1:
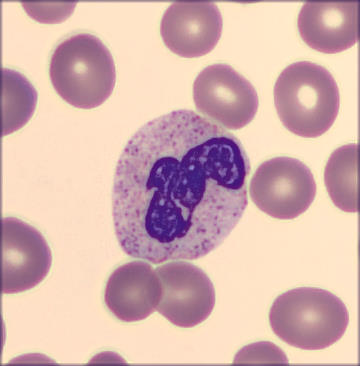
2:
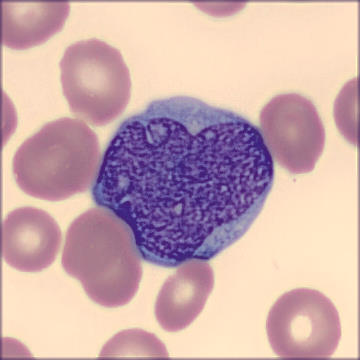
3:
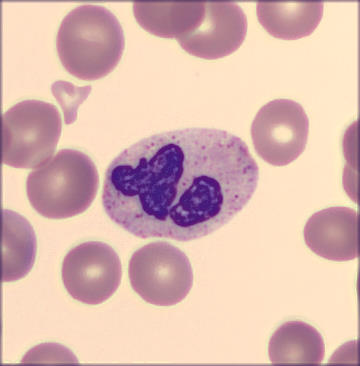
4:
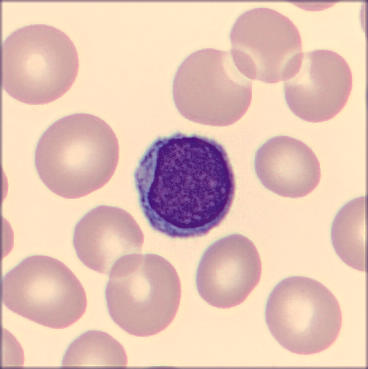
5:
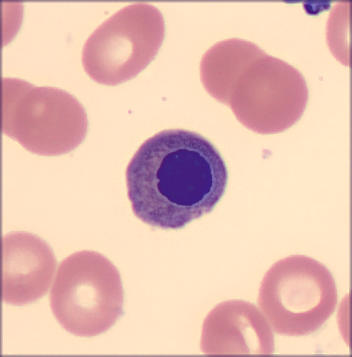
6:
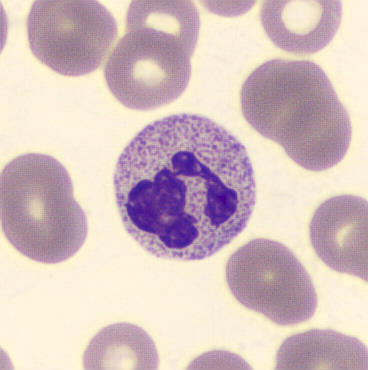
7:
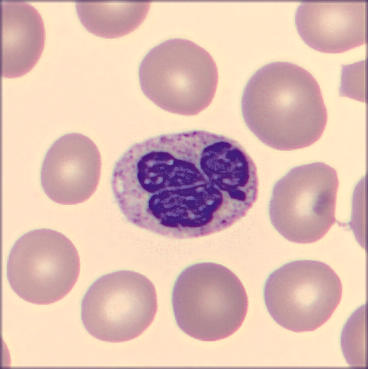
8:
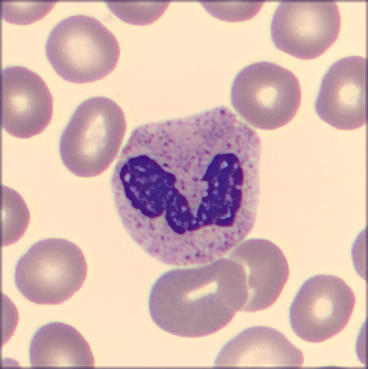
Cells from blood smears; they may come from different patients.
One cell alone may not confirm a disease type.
1: neutrophil
2: undifferentiated blast
3: neutrophil
4: lymphocyte
5: erythroblast
6: neutrophil
7: neutrophil
8: neutrophil